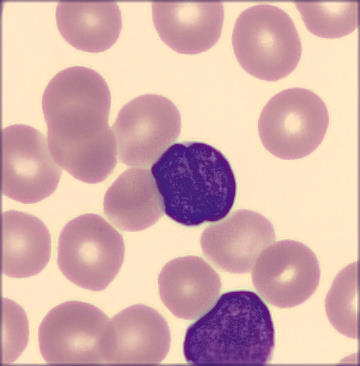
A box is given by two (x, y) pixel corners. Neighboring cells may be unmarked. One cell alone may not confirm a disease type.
Stained blood film.
Follicular lymphoma cell: (148, 275)-(281, 366)
Follicular lymphoma cell: (149, 139)-(239, 226)